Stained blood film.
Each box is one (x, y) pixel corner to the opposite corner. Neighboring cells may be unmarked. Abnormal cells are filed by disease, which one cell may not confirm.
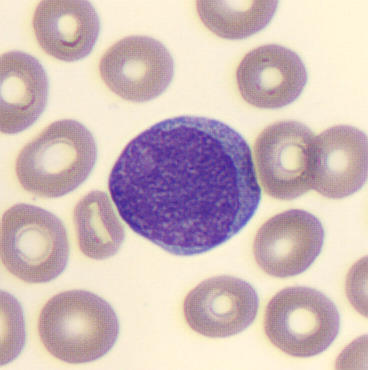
Myeloblast: (106, 112) to (264, 260)